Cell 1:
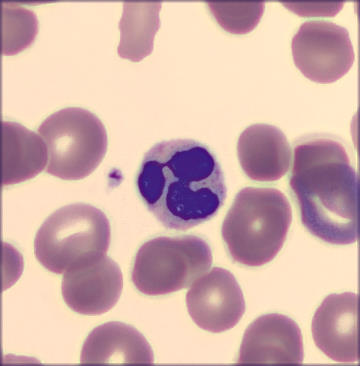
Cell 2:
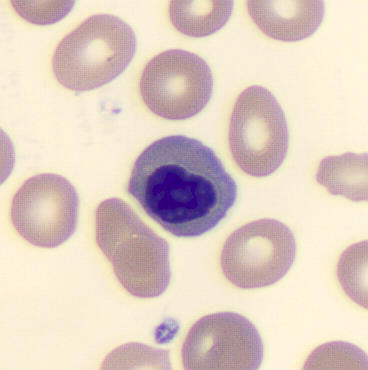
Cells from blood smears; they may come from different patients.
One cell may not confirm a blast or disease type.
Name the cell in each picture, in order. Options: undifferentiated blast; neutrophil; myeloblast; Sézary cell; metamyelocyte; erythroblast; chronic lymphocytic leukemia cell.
Cell 1: neutrophil
Cell 2: erythroblast